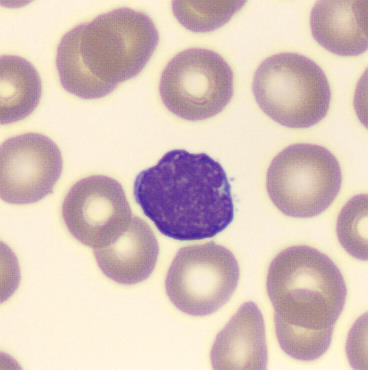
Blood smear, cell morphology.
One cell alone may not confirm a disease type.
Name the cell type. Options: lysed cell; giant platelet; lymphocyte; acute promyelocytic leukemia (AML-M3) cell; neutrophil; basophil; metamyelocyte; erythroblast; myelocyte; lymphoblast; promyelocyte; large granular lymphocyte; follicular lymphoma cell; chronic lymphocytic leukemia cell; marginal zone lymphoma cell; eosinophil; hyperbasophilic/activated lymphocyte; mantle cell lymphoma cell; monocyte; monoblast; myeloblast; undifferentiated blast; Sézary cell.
Lymphoblast.